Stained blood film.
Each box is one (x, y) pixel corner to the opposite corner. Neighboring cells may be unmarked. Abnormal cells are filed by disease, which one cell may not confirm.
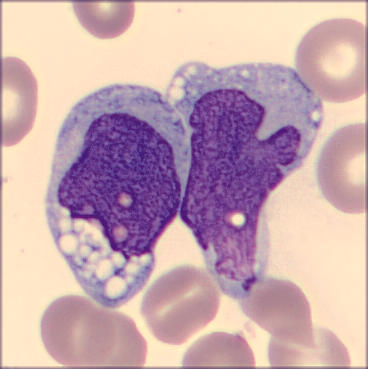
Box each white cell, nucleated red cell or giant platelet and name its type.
Monoblast: (42, 77) to (189, 310)
Monoblast: (166, 51) to (324, 308)